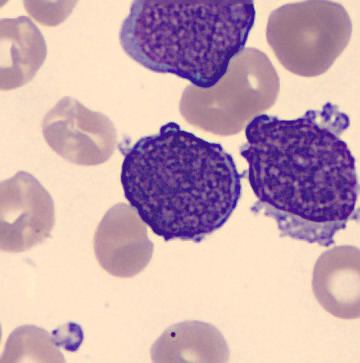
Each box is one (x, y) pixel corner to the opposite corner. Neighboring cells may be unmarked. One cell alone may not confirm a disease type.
Stained blood film.
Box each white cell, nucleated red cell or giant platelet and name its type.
Lymphoblast: (116, 0) to (242, 91)
Lymphoblast: (118, 121) to (242, 244)
Lymphoblast: (239, 104) to (358, 248)
3 cells are marked: lymphoblast (3).